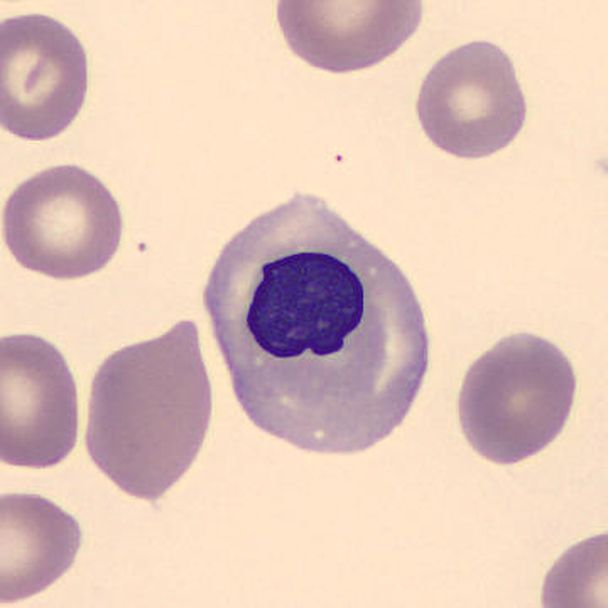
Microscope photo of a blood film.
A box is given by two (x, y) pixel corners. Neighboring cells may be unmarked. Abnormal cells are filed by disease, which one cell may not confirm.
Erythroblast: (205, 191)-(429, 459)